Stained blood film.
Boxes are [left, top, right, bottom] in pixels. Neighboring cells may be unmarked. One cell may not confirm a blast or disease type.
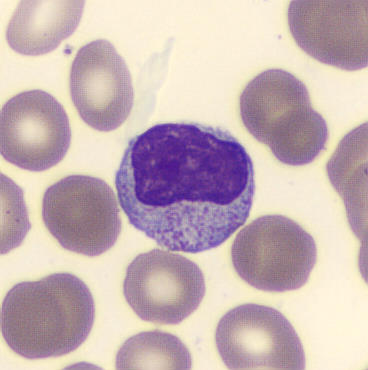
[111, 116, 257, 254]: large granular lymphocyte